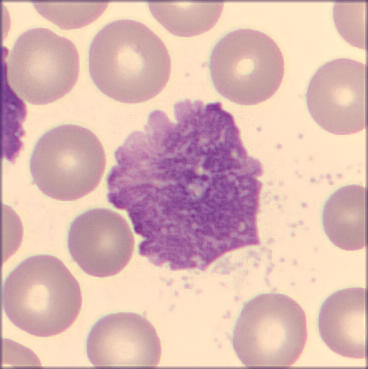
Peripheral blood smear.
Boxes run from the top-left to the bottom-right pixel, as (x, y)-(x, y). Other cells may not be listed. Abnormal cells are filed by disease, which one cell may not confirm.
(104, 100)-(263, 274): lysed cell